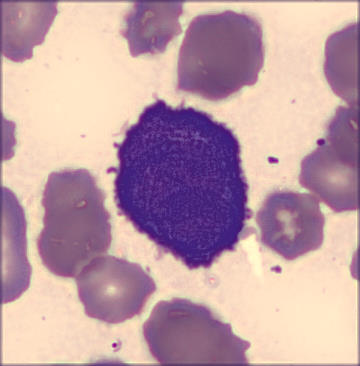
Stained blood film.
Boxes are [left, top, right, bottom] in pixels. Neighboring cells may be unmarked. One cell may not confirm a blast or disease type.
Acute promyelocytic leukemia (AML-M3) cell: [111, 102, 252, 268]